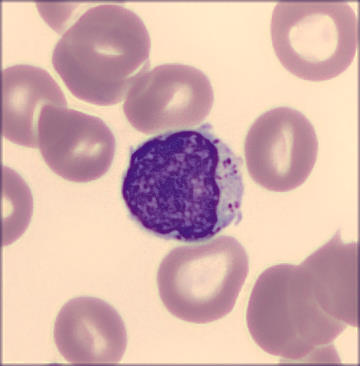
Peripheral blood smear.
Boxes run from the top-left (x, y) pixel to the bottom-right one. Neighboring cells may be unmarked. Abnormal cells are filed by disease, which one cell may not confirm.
Large granular lymphocyte: (120, 124) to (244, 243)